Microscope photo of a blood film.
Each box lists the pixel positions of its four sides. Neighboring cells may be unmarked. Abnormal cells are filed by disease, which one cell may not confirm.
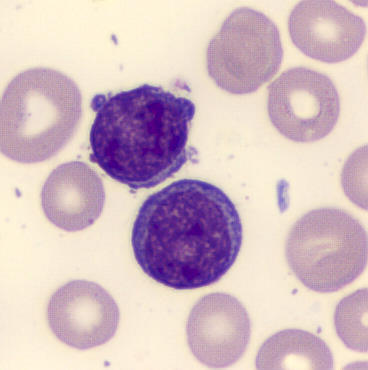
Lymphoblast: left=87, top=79, right=196, bottom=189
Lymphoblast: left=129, top=175, right=244, bottom=292